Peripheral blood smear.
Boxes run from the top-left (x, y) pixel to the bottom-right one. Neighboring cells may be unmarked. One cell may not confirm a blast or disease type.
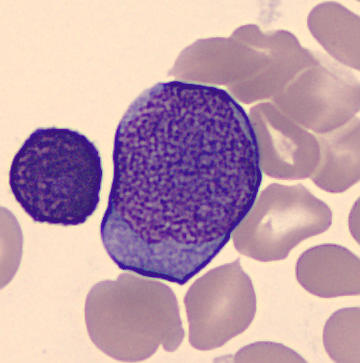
Lymphocyte: (12, 77) to (90, 238)
Myeloblast: (101, 82) to (261, 284)